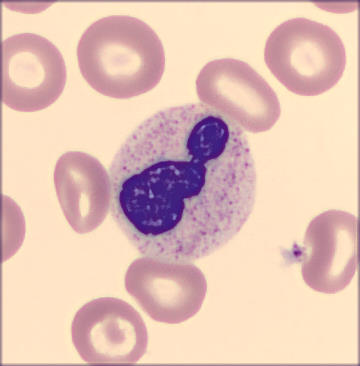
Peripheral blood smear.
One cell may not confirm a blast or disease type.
Classified as a neutrophil.